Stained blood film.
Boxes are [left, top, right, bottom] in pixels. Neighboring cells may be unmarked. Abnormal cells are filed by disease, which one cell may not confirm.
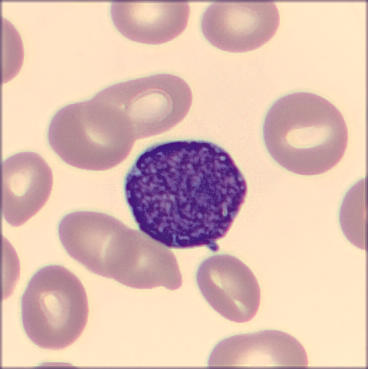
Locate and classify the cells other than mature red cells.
Lymphoblast: [123, 136, 247, 249]